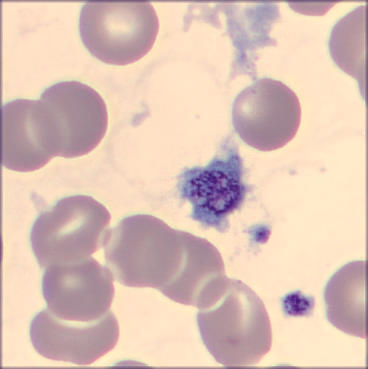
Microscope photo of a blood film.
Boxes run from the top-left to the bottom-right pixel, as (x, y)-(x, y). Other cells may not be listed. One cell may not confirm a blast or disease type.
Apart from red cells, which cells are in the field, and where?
Giant platelet: (172, 144)-(247, 232)